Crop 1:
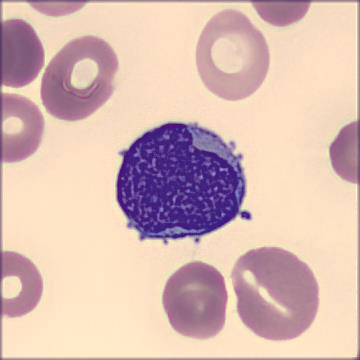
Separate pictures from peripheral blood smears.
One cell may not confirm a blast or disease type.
Undifferentiated blast.
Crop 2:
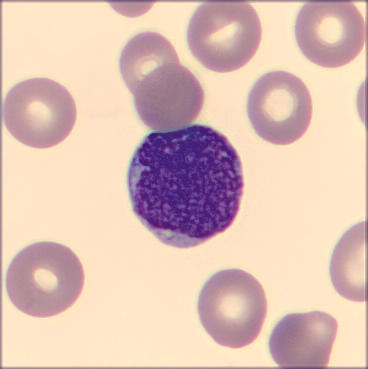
Lymphoblast.
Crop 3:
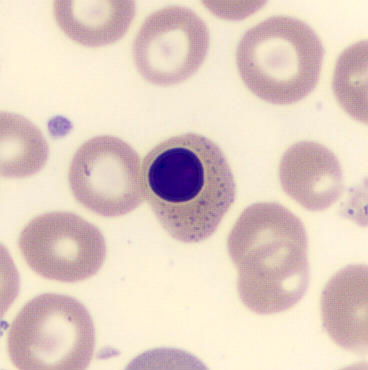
Erythroblast.